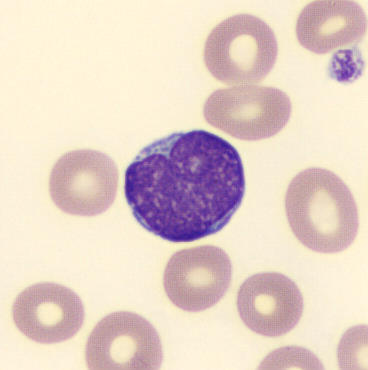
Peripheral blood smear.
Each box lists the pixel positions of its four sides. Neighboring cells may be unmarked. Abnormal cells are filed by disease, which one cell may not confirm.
left=122, top=126, right=248, bottom=243: mantle cell lymphoma cell